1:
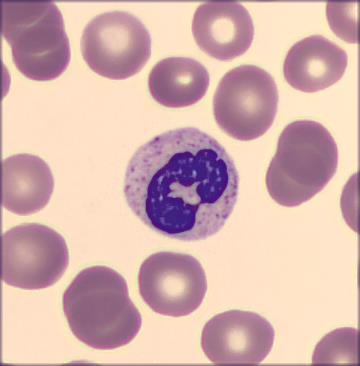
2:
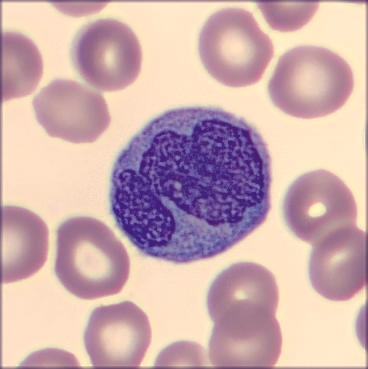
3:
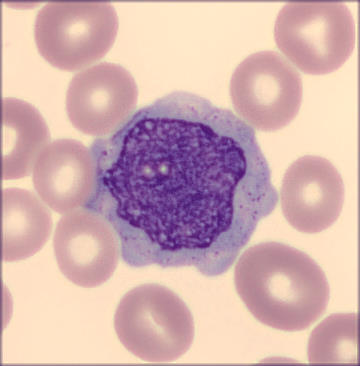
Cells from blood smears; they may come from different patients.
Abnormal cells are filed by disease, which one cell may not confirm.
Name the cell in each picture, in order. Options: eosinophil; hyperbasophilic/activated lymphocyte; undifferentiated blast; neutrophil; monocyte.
1: neutrophil
2: monocyte
3: monocyte